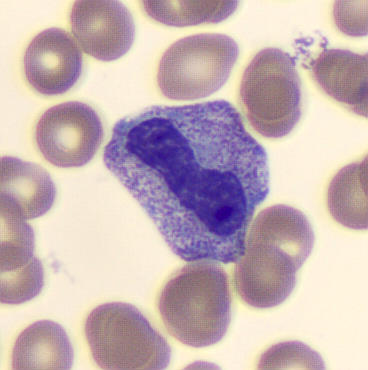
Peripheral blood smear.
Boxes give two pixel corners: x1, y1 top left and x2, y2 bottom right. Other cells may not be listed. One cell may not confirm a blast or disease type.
x1=99 y1=94 x2=273 y2=269: metamyelocyte